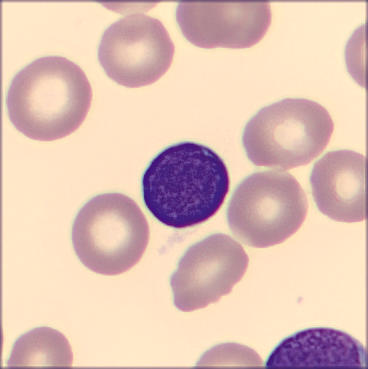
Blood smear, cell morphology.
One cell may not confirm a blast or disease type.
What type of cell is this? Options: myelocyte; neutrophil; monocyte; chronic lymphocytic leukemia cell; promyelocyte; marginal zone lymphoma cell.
Chronic lymphocytic leukemia cell.